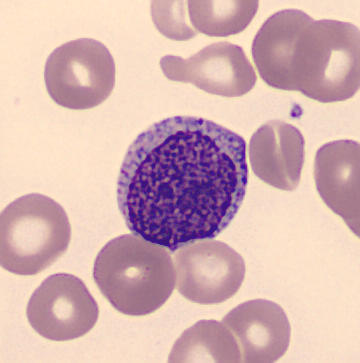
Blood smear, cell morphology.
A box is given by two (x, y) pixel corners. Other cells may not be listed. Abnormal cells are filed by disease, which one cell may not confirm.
Myelocyte: (114, 114)-(251, 255)